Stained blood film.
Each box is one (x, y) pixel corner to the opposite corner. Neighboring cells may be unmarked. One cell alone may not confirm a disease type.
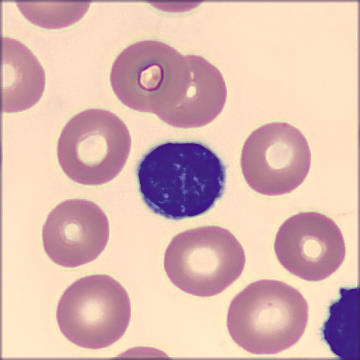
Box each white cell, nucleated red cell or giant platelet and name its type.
Chronic lymphocytic leukemia cell: (135, 137) to (226, 220)
Chronic lymphocytic leukemia cell: (319, 282) to (359, 358)